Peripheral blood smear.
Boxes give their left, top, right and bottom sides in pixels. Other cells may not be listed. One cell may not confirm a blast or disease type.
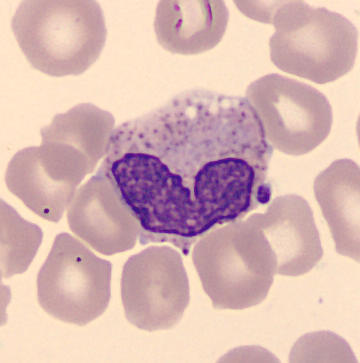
Metamyelocyte: left=104, top=86, right=272, bottom=250